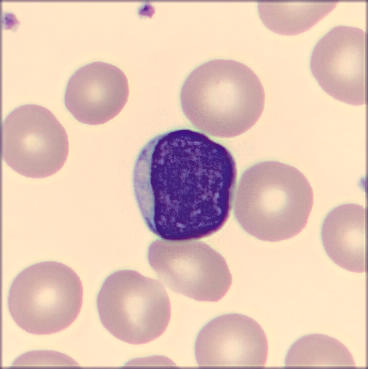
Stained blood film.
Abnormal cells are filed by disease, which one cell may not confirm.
Chronic lymphocytic leukemia cell.